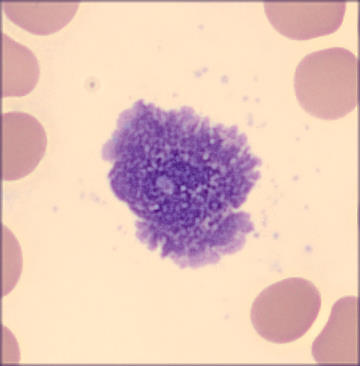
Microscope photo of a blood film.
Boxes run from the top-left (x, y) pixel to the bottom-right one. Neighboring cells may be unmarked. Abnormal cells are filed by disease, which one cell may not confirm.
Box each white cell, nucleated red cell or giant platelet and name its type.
Lysed cell: (101, 101) to (261, 270)